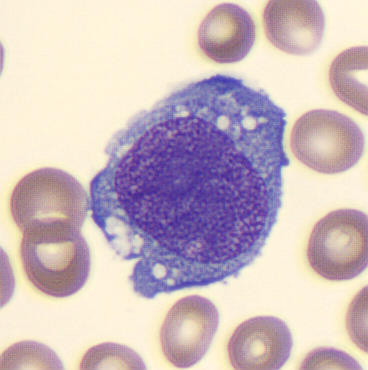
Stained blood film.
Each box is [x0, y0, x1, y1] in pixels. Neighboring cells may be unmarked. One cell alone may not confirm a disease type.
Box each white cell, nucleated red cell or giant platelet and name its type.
Monoblast: [85, 66, 290, 298]